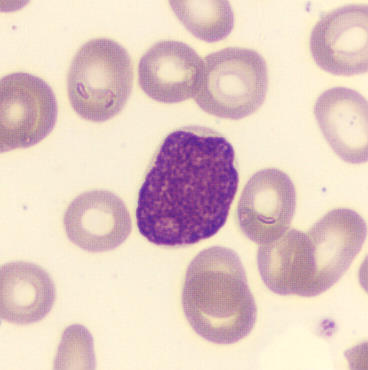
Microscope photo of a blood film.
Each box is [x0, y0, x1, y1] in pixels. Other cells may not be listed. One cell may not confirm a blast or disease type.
Lymphoblast: [132, 122, 241, 250]